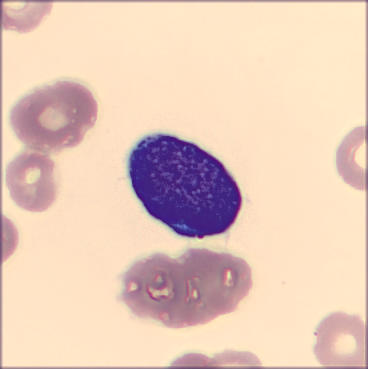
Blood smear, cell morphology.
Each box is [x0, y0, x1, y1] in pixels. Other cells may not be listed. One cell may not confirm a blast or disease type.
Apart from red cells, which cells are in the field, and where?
Lymphoblast: [125, 130, 243, 241]